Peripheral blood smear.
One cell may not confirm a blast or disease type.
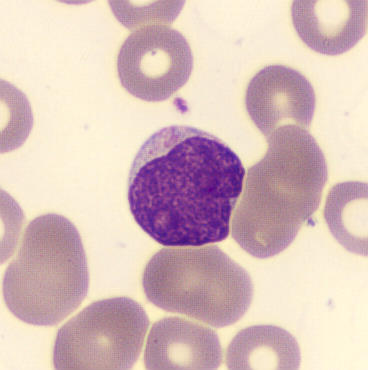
Classified as a myeloblast.